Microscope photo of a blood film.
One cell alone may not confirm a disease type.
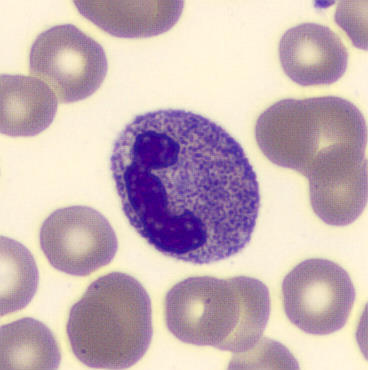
The cell is a neutrophil.